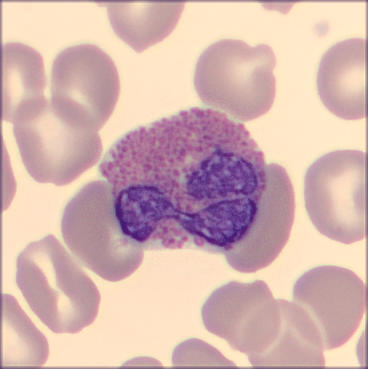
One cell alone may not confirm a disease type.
Blood smear, cell morphology.
Cell type: eosinophil.